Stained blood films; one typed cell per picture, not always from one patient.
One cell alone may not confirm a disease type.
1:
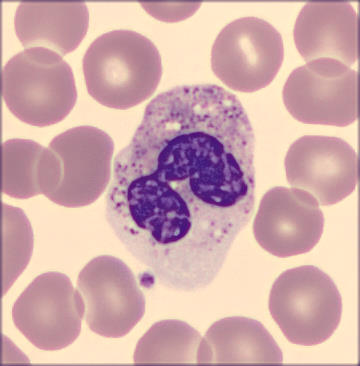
Neutrophil.
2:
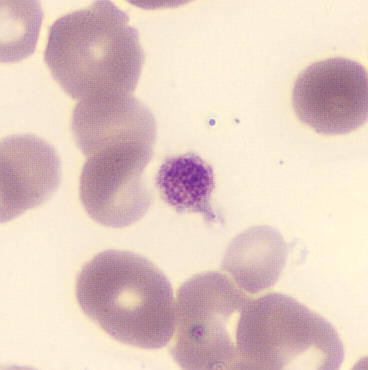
Giant platelet.
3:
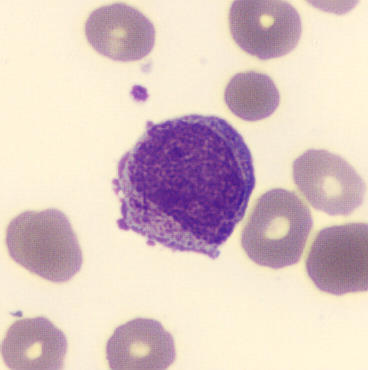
Acute promyelocytic leukemia (AML-M3) cell.
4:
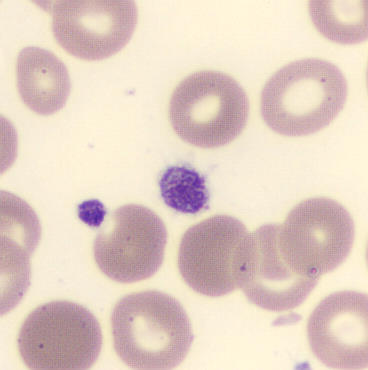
Giant platelet.